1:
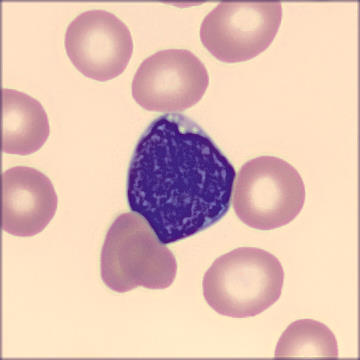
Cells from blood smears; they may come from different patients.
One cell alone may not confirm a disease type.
Undifferentiated blast.
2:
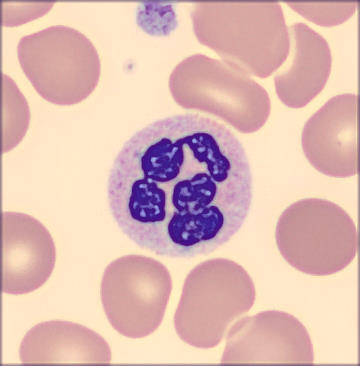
Neutrophil.